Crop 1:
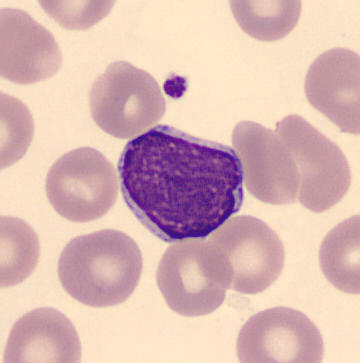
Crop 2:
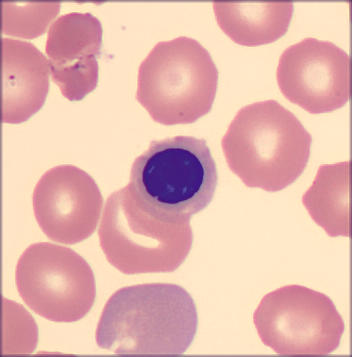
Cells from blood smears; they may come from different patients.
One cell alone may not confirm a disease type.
Crop 1: chronic lymphocytic leukemia cell
Crop 2: erythroblast